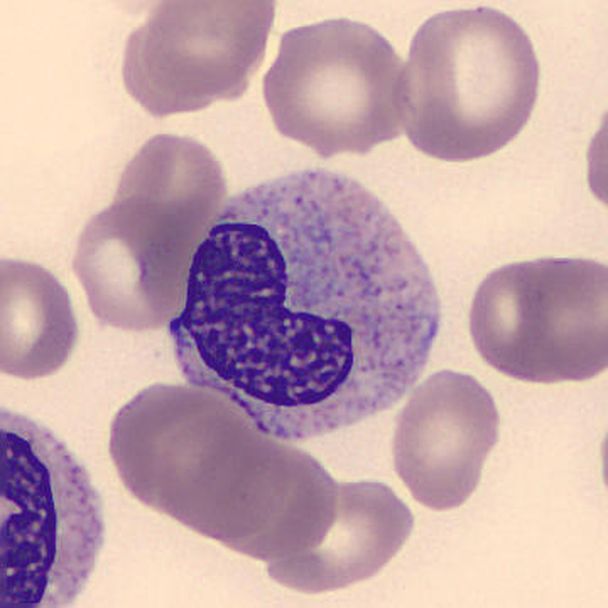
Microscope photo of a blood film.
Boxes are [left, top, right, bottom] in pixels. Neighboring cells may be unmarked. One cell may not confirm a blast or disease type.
Metamyelocyte: [0, 392, 107, 608]
Metamyelocyte: [166, 167, 443, 444]